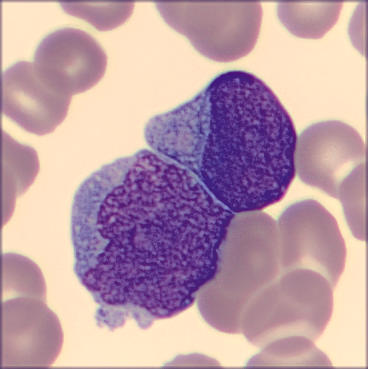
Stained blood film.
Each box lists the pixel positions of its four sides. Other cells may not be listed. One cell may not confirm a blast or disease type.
Myeloblast: left=67, top=150, right=224, bottom=328
Myeloblast: left=149, top=43, right=299, bottom=217